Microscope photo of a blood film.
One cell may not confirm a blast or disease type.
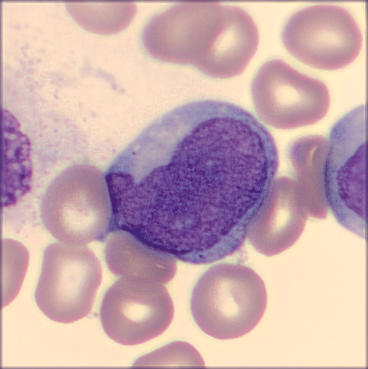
Monoblast.